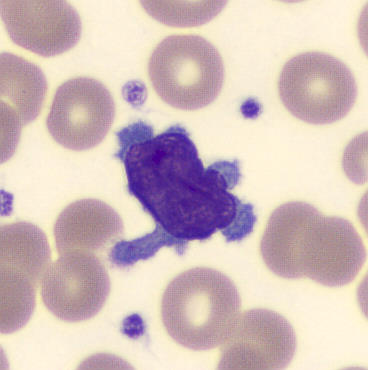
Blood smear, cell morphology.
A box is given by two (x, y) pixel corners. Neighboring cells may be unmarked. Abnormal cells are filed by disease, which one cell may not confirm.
Lymphocyte: (115, 120)-(245, 244)